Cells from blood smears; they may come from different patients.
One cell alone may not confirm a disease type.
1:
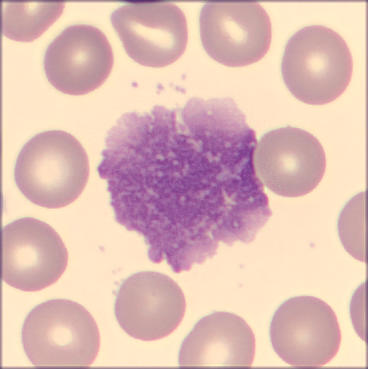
Lysed cell.
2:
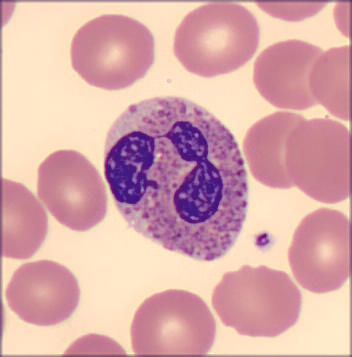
Eosinophil.
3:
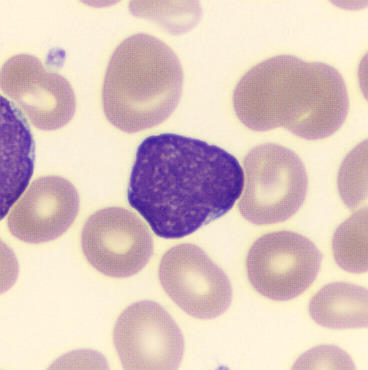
Mantle cell lymphoma cell.